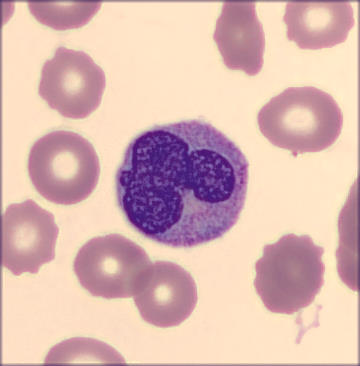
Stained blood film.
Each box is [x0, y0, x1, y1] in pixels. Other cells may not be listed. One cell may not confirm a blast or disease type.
Monocyte: [113, 117, 252, 250]